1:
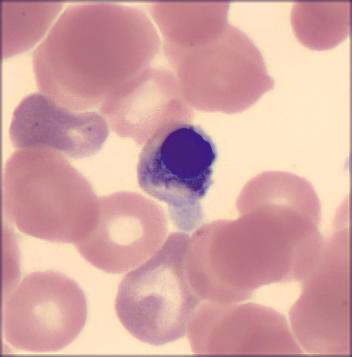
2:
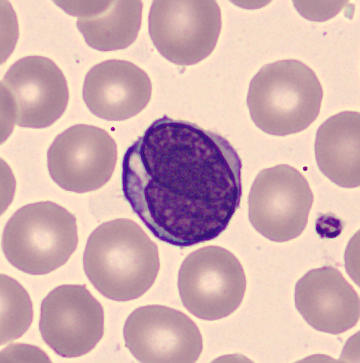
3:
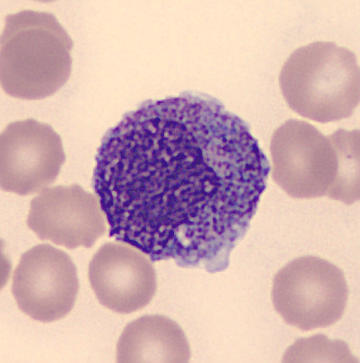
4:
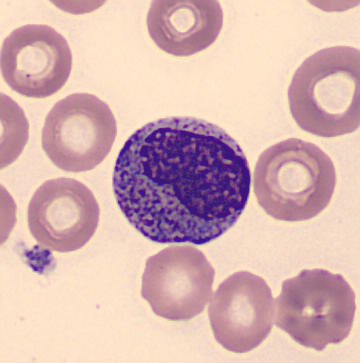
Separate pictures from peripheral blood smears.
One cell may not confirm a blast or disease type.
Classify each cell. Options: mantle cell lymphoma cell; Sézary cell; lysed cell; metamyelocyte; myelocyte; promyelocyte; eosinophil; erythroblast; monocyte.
1: erythroblast
2: Sézary cell
3: promyelocyte
4: myelocyte